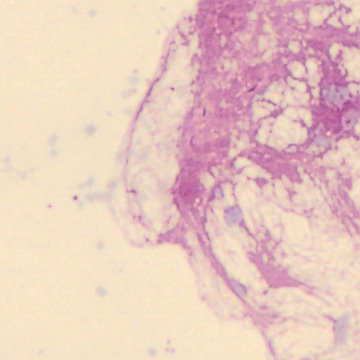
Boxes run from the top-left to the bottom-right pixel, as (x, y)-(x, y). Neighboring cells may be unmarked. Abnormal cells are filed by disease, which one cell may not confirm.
Stained blood film.
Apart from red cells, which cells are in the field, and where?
Lysed cell: (174, 7)-(356, 353)